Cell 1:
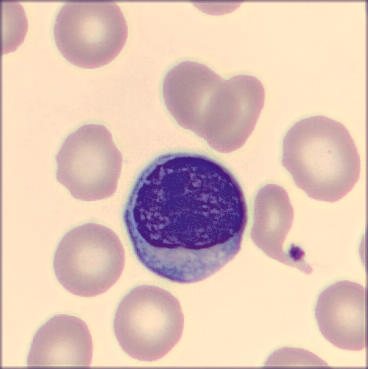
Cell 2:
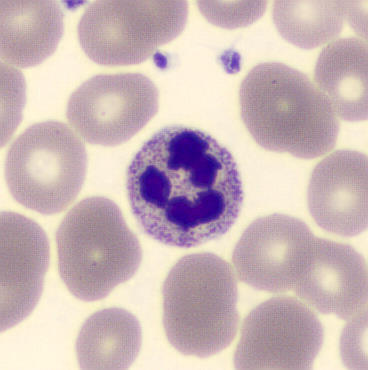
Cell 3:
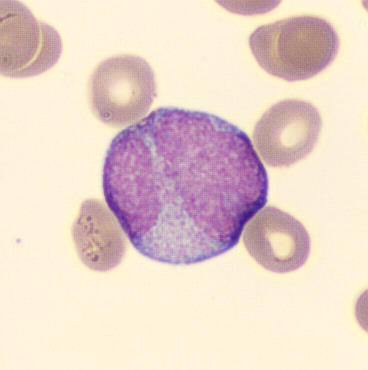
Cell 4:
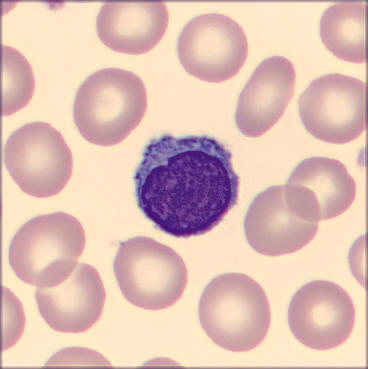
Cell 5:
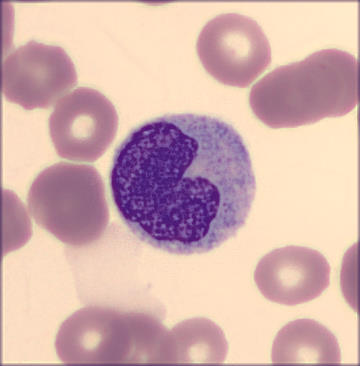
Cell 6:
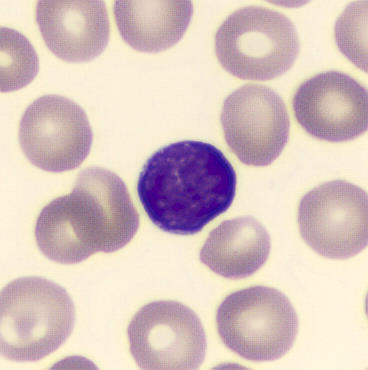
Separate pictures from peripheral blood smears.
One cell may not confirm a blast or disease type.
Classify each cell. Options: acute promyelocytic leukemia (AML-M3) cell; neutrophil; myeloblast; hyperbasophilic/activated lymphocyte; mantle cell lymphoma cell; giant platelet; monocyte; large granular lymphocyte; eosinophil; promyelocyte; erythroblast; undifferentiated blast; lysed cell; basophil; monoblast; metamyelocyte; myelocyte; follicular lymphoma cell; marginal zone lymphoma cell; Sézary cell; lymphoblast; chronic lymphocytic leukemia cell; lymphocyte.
Cell 1: chronic lymphocytic leukemia cell
Cell 2: neutrophil
Cell 3: acute promyelocytic leukemia (AML-M3) cell
Cell 4: lymphocyte
Cell 5: monocyte
Cell 6: marginal zone lymphoma cell